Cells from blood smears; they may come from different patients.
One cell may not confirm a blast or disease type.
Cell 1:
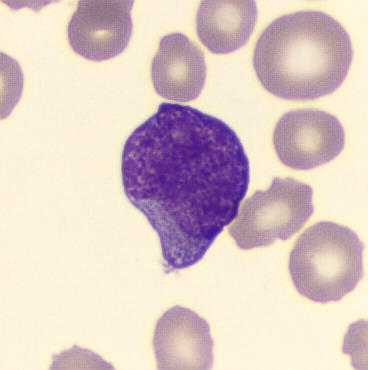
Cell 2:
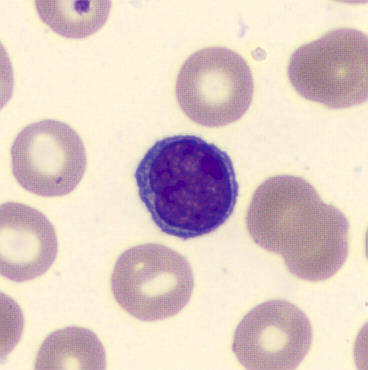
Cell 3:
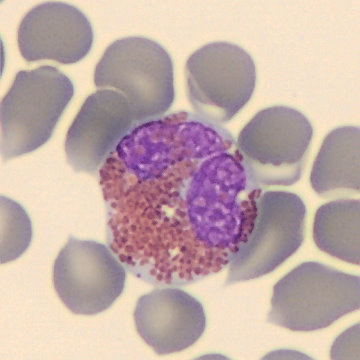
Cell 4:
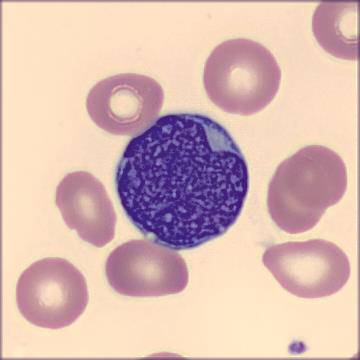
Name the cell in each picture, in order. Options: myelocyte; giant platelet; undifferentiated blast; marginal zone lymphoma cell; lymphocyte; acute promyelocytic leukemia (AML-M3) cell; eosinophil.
Cell 1: acute promyelocytic leukemia (AML-M3) cell
Cell 2: lymphocyte
Cell 3: eosinophil
Cell 4: undifferentiated blast